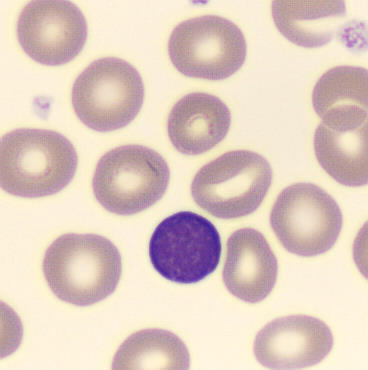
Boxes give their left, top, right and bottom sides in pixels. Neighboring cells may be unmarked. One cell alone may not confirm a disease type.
Peripheral blood smear.
Follicular lymphoma cell: left=146, top=209, right=223, bottom=285